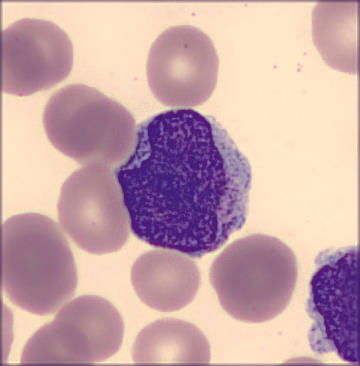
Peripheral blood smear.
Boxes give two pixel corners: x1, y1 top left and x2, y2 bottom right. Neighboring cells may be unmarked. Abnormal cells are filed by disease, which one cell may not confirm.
Acute promyelocytic leukemia (AML-M3) cell: x1=115 y1=107 x2=253 y2=257